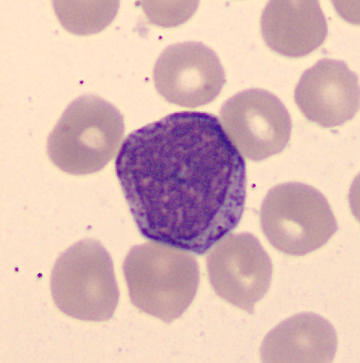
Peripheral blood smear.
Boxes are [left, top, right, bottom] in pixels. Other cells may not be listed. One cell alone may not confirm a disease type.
Myelocyte: [114, 109, 249, 255]